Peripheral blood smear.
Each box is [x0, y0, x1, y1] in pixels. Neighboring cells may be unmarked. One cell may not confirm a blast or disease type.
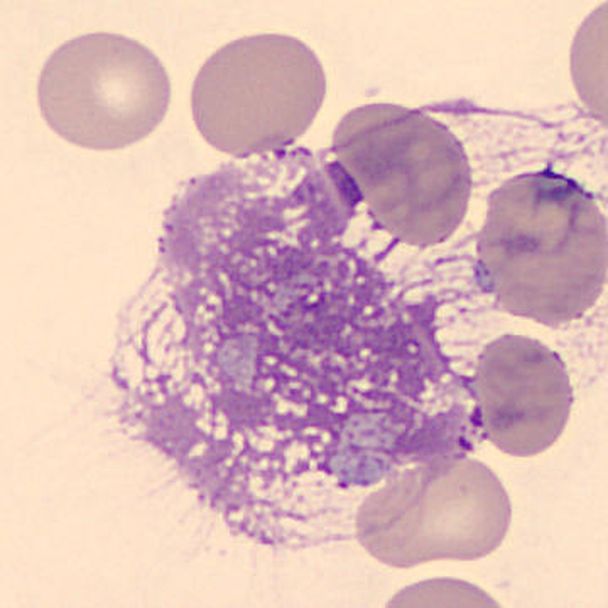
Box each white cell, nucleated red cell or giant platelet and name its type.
Lysed cell: [111, 113, 536, 565]